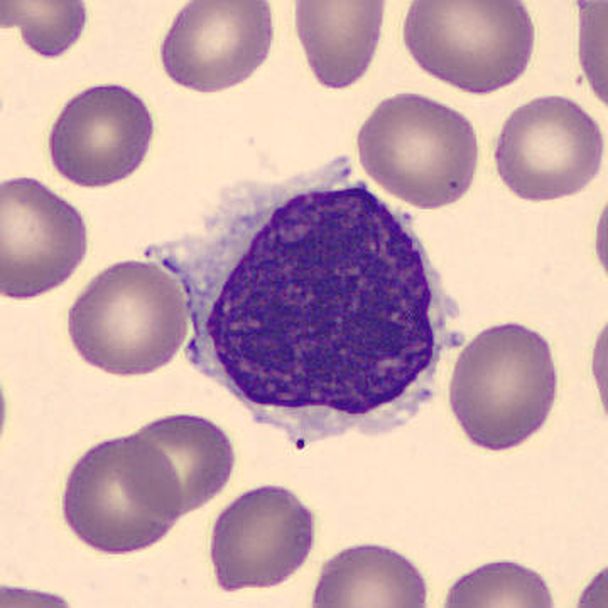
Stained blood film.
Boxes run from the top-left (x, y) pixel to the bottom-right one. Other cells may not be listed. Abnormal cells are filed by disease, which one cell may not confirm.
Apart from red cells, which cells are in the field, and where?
Marginal zone lymphoma cell: (180, 164) to (455, 450)